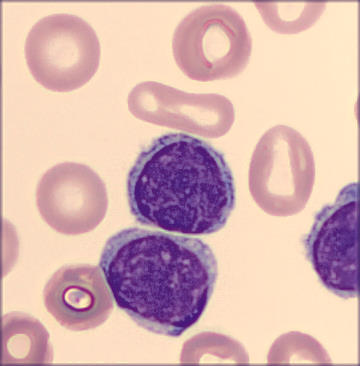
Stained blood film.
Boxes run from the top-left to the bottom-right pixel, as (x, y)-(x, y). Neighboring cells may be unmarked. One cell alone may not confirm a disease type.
Chronic lymphocytic leukemia cell: (98, 227)-(219, 338)
Chronic lymphocytic leukemia cell: (124, 131)-(237, 236)